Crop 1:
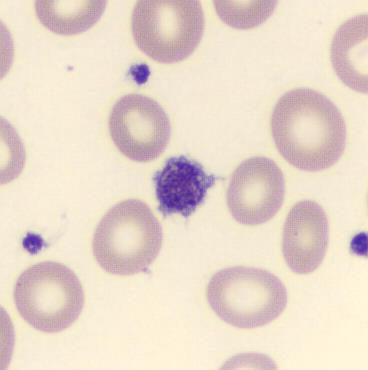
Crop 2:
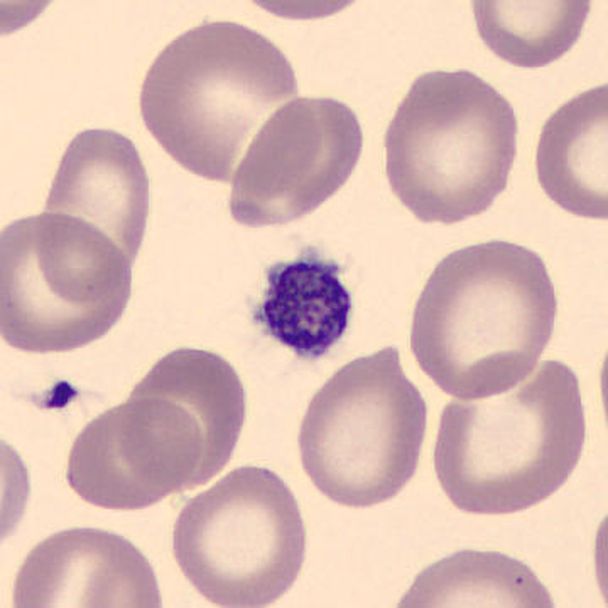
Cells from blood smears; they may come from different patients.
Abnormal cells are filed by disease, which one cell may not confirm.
Crop 1: giant platelet
Crop 2: giant platelet